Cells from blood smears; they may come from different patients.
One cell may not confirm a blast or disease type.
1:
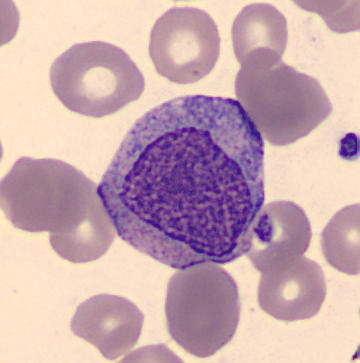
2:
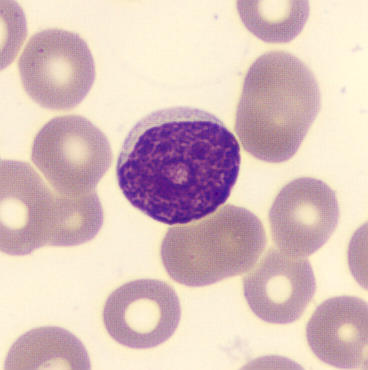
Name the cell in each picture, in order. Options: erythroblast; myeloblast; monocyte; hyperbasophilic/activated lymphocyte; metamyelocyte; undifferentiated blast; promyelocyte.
1: promyelocyte
2: myeloblast